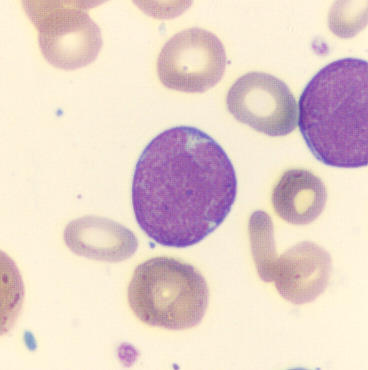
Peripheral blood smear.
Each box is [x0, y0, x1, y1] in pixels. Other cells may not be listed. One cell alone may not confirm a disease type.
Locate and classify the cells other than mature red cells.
Lymphoblast: [128, 122, 240, 250]
Lymphoblast: [295, 51, 368, 171]